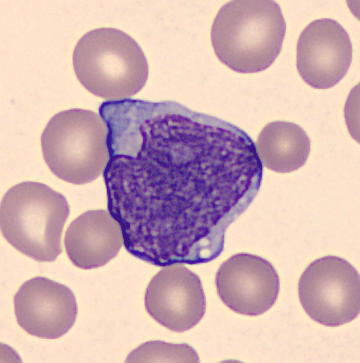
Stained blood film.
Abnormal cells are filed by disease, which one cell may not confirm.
The cell is a lymphoblast.